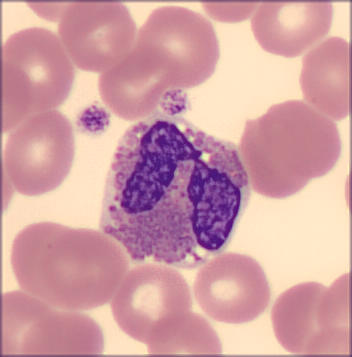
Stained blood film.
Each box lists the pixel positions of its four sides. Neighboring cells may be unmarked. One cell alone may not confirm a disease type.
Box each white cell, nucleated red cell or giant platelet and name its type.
Eosinophil: left=97, top=113, right=249, bottom=267